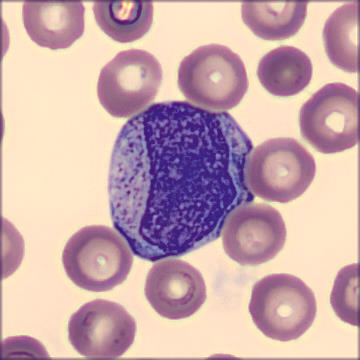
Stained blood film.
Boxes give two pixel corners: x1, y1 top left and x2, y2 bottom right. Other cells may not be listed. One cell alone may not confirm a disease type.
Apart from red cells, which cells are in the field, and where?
Acute promyelocytic leukemia (AML-M3) cell: x1=104 y1=96 x2=253 y2=260